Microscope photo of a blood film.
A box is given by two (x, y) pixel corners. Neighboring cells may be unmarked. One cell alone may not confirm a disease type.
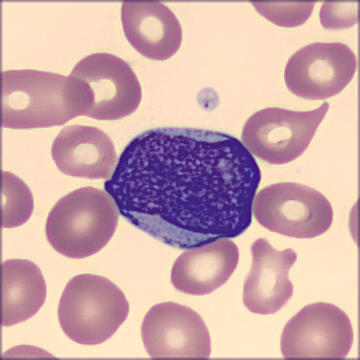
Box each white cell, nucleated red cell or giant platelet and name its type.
Undifferentiated blast: (103, 121)-(261, 252)